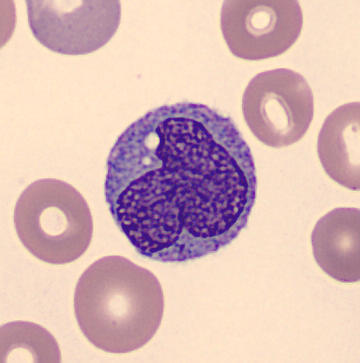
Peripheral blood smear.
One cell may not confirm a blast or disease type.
Cell type: monoblast.